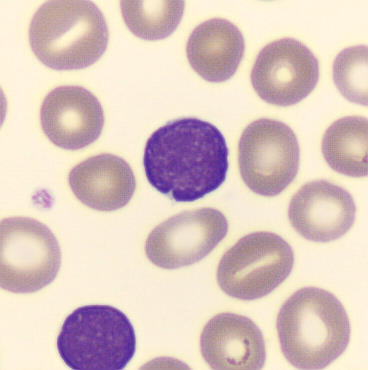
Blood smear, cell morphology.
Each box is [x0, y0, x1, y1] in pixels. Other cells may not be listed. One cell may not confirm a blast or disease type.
Follicular lymphoma cell: [140, 113, 232, 203]